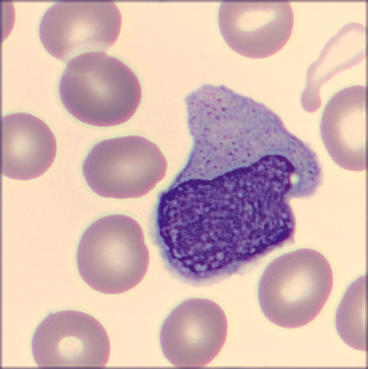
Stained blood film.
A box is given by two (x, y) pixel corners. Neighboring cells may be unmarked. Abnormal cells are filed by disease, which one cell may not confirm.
(152, 84)-(319, 286): monocyte